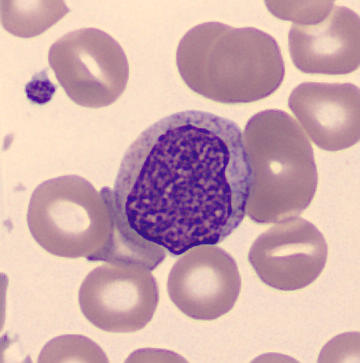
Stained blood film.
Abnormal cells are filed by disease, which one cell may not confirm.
The cell is a myelocyte.